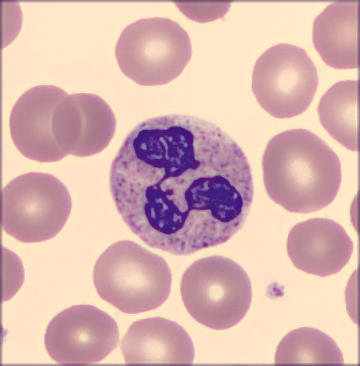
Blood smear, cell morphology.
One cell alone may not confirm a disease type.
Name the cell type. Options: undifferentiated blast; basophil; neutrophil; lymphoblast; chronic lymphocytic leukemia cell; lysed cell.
Neutrophil.